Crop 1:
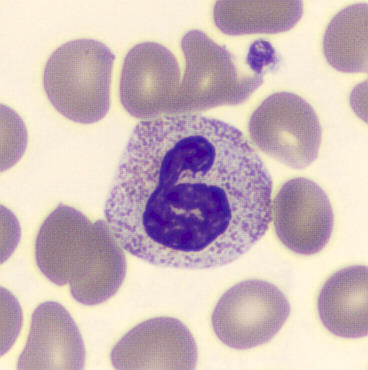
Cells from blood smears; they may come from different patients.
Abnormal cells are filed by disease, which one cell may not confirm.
Neutrophil.
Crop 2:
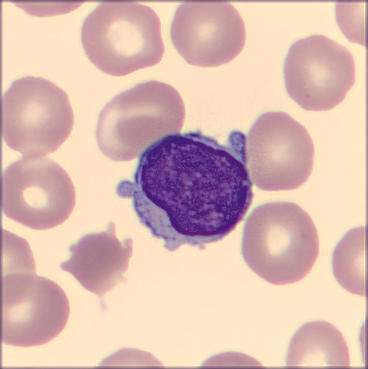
Lymphocyte.